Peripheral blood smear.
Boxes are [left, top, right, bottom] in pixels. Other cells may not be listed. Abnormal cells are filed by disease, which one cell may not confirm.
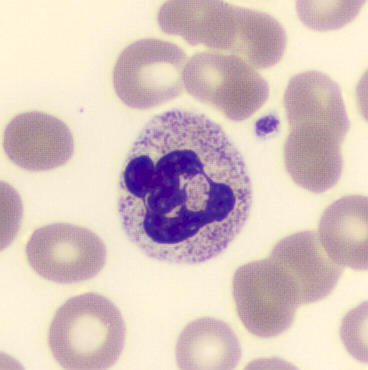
Neutrophil: [115, 108, 255, 267]